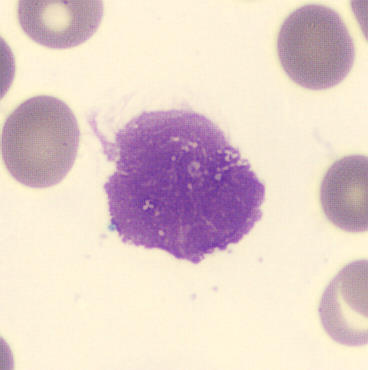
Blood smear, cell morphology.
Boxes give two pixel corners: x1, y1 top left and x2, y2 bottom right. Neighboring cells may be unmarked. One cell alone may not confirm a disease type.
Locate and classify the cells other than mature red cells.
Lysed cell: x1=102 y1=107 x2=265 y2=263